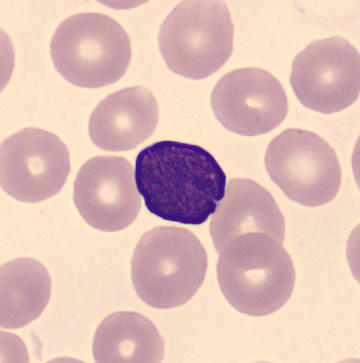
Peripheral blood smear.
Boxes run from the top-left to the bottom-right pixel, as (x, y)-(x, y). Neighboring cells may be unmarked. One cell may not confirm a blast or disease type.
Follicular lymphoma cell: (132, 137)-(227, 224)